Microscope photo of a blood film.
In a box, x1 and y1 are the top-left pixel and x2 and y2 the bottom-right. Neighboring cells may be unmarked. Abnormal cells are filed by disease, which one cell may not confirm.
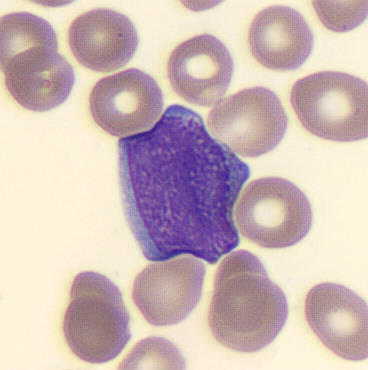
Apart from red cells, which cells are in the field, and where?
Myeloblast: x1=113 y1=104 x2=251 y2=271